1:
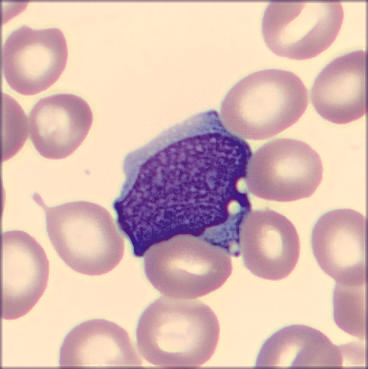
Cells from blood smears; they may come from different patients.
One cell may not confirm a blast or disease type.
Lymphoblast.
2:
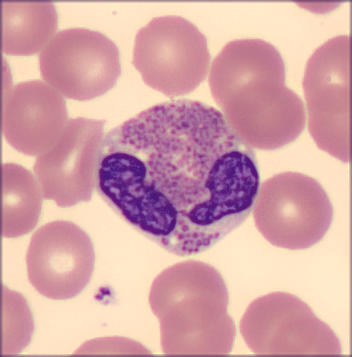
Eosinophil.
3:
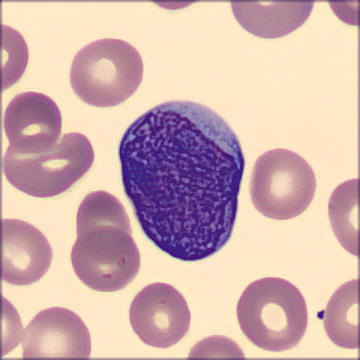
Acute promyelocytic leukemia (AML-M3) cell.